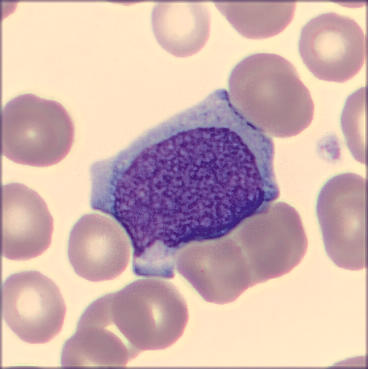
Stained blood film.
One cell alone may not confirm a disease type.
Myeloblast.